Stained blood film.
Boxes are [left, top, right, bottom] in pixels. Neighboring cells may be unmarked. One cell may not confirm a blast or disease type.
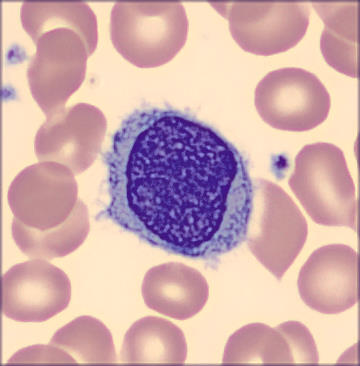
Marginal zone lymphoma cell: [101, 103, 253, 261]